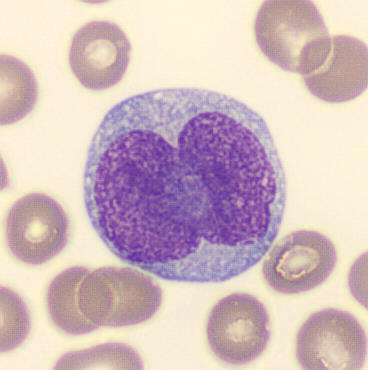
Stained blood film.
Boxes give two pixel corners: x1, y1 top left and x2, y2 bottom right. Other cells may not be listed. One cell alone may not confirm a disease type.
x1=78 y1=80 x2=294 y2=286: monoblast